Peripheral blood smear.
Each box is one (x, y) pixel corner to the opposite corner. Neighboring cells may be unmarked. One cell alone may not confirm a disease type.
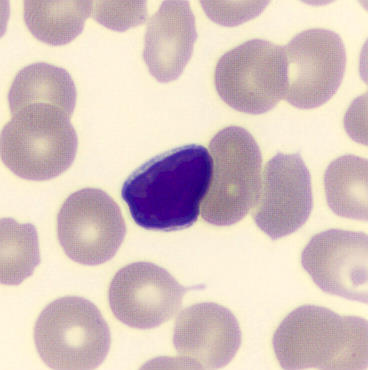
Chronic lymphocytic leukemia cell: (118, 141) to (216, 231)